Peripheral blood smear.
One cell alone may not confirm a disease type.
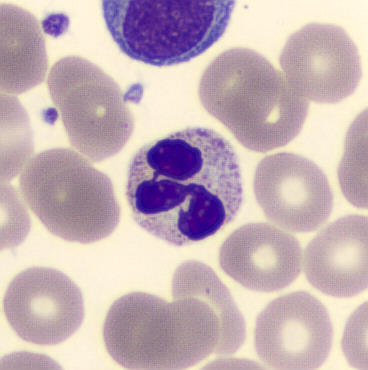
Neutrophil.